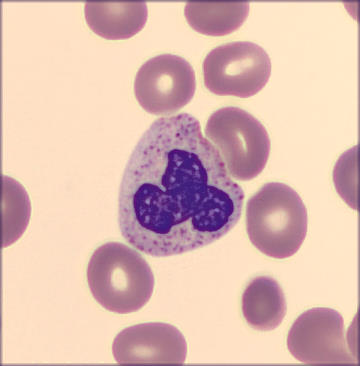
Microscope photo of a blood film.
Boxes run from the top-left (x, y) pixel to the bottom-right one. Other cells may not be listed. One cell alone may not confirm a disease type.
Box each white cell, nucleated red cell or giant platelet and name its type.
Neutrophil: (116, 115) to (243, 258)